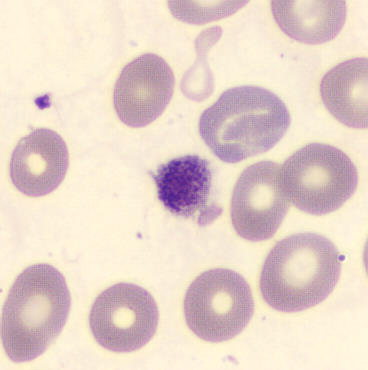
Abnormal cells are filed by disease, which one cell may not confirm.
Blood smear, cell morphology.
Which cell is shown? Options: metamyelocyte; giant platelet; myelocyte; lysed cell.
Giant platelet.